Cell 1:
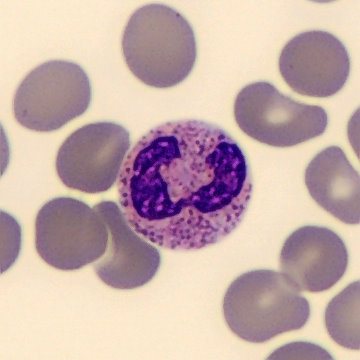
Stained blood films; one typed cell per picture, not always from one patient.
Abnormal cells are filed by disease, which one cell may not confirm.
Neutrophil.
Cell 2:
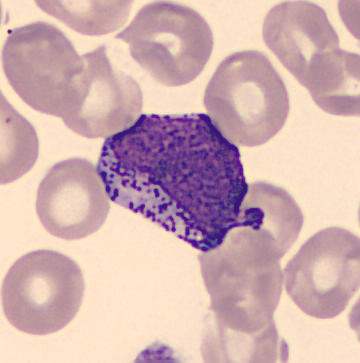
Basophil.